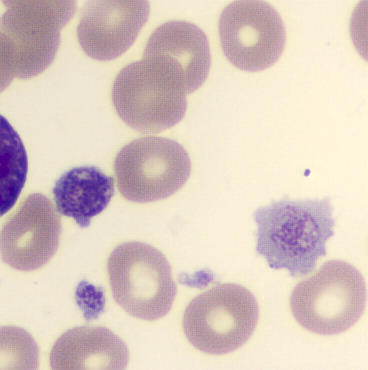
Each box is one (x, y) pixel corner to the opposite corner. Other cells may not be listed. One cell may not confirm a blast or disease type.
Blood smear, cell morphology.
Giant platelet: (52, 165) to (114, 226)
Giant platelet: (252, 197) to (334, 275)